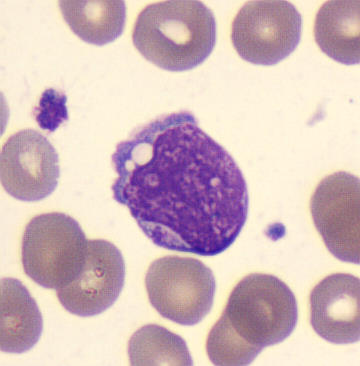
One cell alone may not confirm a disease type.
Stained blood film.
Mantle cell lymphoma cell.